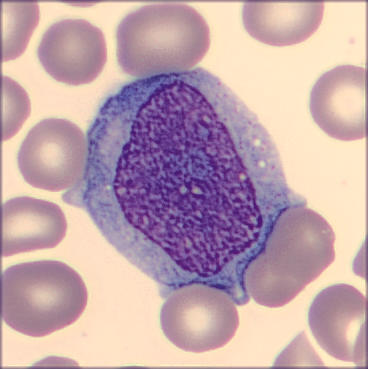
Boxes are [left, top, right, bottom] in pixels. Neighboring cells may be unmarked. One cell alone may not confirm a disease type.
Microscope photo of a blood film.
Monoblast: [69, 63, 291, 304]